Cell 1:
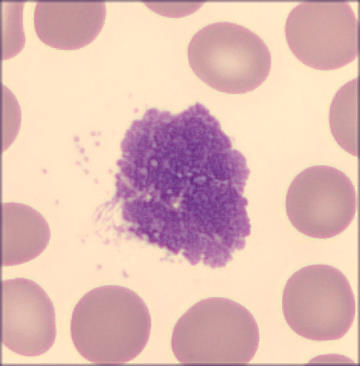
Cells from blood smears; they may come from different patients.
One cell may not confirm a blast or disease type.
Lysed cell.
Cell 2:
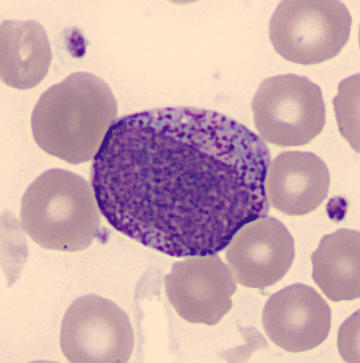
Promyelocyte.
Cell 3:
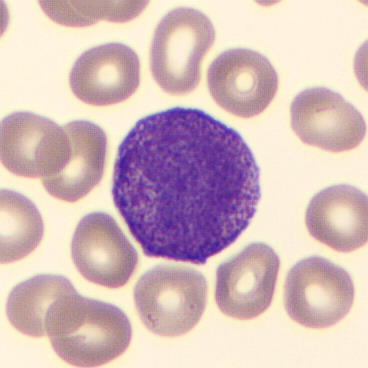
Acute promyelocytic leukemia (AML-M3) cell.
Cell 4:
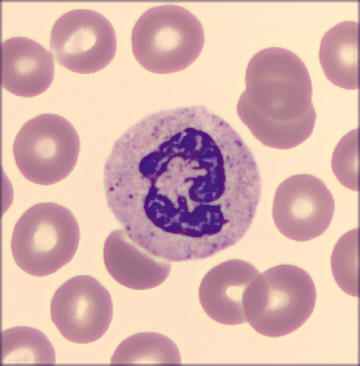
Neutrophil.
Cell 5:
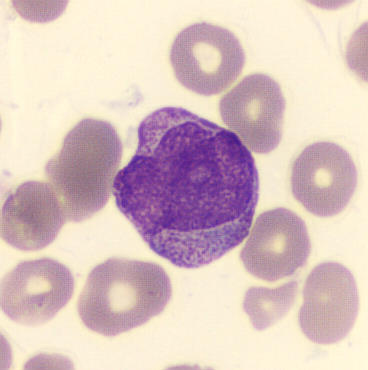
Acute promyelocytic leukemia (AML-M3) cell.
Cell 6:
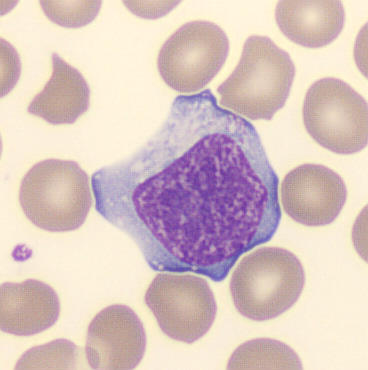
Hyperbasophilic/activated lymphocyte.